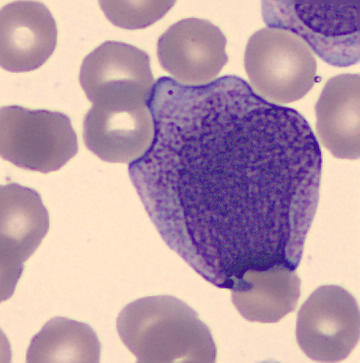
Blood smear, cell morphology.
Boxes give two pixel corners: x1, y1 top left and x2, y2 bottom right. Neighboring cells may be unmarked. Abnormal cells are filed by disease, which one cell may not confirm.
Acute promyelocytic leukemia (AML-M3) cell: x1=128 y1=70 x2=320 y2=295